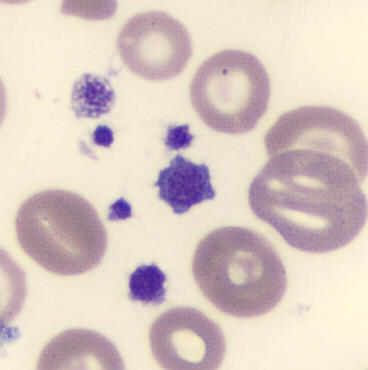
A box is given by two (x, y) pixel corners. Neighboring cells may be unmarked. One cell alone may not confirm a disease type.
Blood smear, cell morphology.
(146, 159)-(216, 219): giant platelet